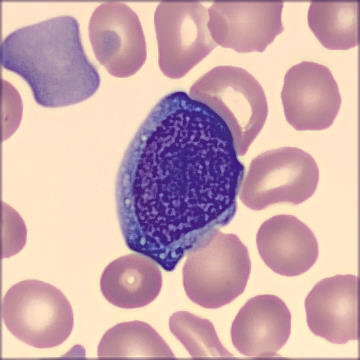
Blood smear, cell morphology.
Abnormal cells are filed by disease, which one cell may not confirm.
Classified as a lymphoblast.